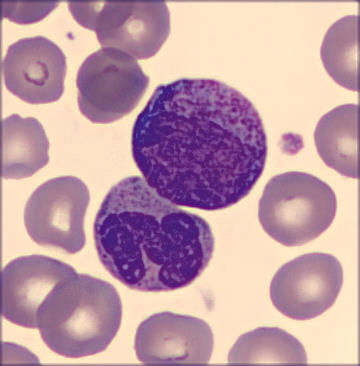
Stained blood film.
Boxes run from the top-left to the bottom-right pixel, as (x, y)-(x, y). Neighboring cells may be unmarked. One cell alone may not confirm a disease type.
(74, 184)-(218, 285): neutrophil
(130, 77)-(269, 213): myelocyte